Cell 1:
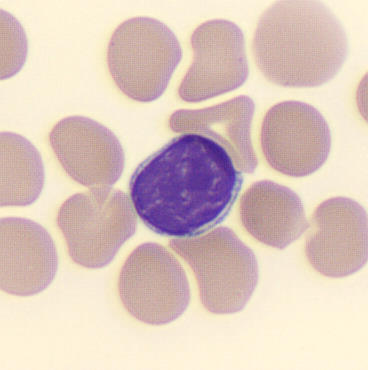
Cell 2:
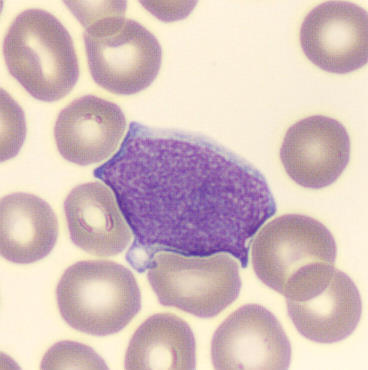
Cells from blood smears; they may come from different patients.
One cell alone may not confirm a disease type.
Cell 1: chronic lymphocytic leukemia cell
Cell 2: undifferentiated blast